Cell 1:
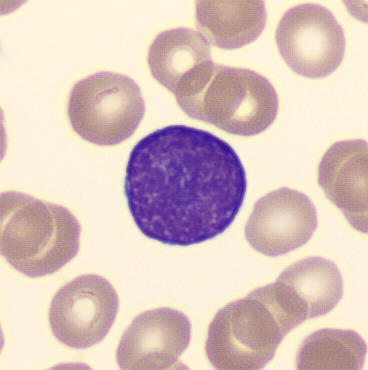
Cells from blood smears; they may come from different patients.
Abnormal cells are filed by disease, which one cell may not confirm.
Mantle cell lymphoma cell.
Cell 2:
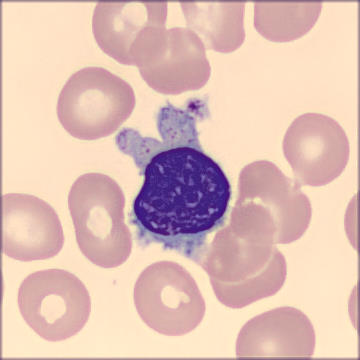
Large granular lymphocyte.
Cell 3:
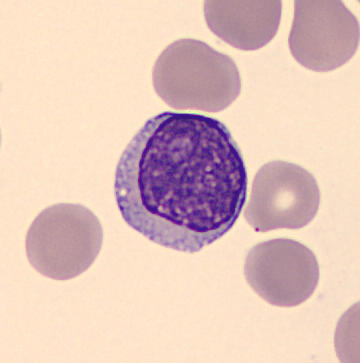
Chronic lymphocytic leukemia cell.
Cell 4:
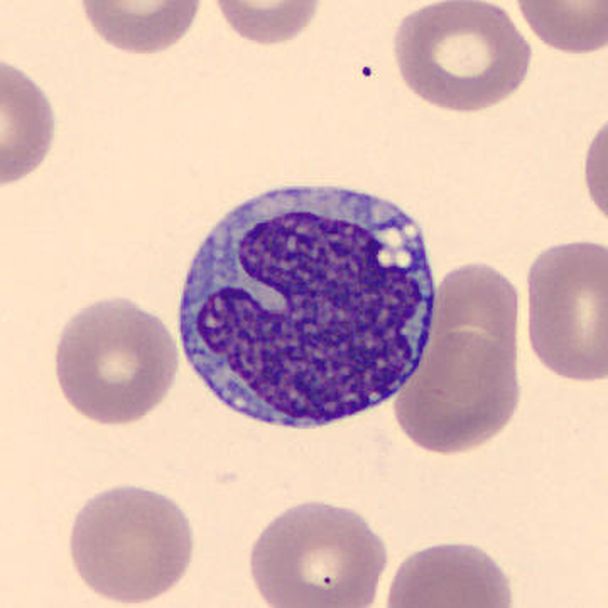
Monoblast.
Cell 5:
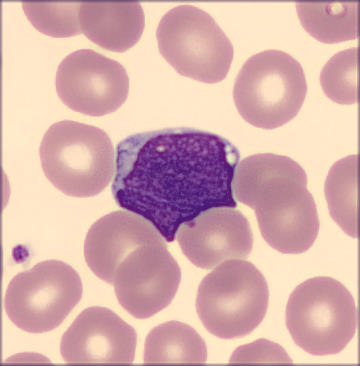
Follicular lymphoma cell.
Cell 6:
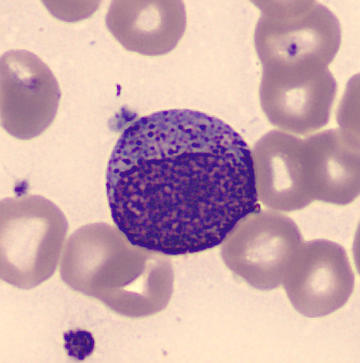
Large granular lymphocyte.